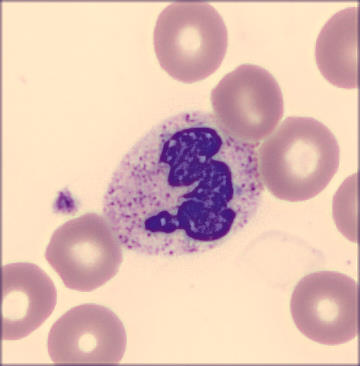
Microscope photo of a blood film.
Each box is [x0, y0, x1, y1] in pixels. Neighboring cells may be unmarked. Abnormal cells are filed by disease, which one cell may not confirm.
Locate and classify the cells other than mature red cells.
Neutrophil: [102, 109, 262, 258]